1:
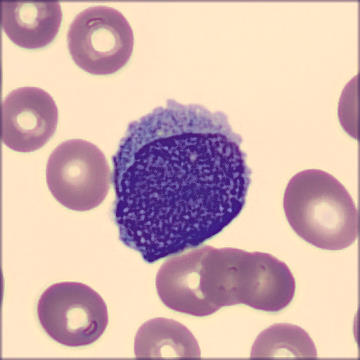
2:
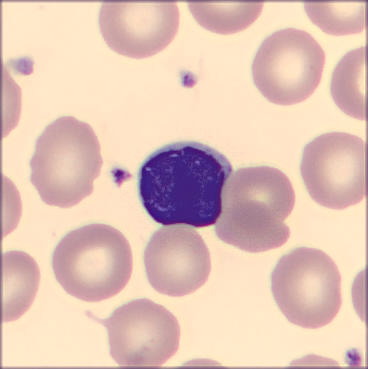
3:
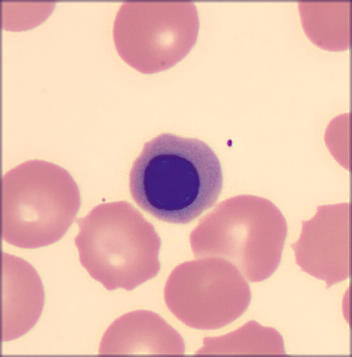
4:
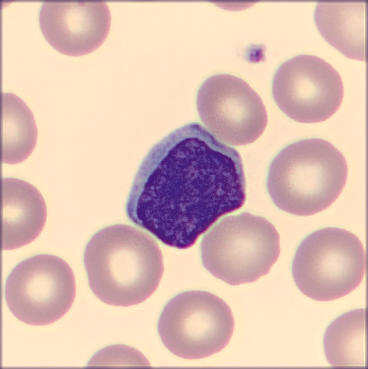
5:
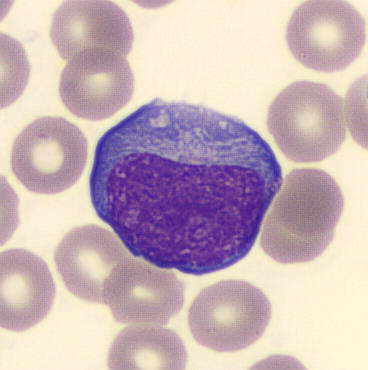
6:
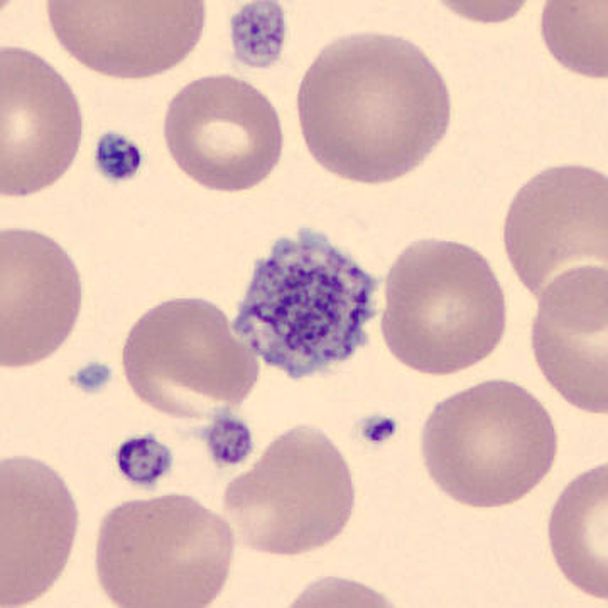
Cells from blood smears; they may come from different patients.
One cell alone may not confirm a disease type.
1: acute promyelocytic leukemia (AML-M3) cell
2: chronic lymphocytic leukemia cell
3: erythroblast
4: chronic lymphocytic leukemia cell
5: hyperbasophilic/activated lymphocyte
6: giant platelet